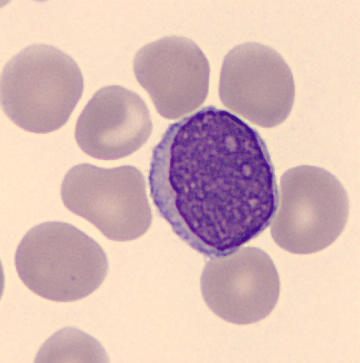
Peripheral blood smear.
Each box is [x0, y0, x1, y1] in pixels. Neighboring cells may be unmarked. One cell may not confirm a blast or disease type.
Mantle cell lymphoma cell: [148, 103, 277, 260]